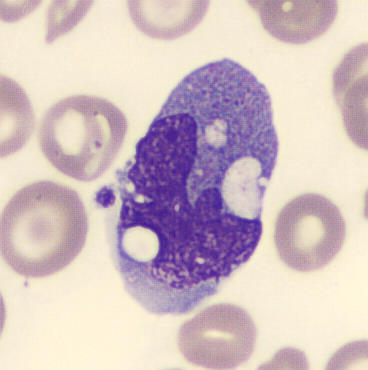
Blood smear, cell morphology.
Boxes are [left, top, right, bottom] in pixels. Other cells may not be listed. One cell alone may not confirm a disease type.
Monocyte: [110, 55, 282, 317]